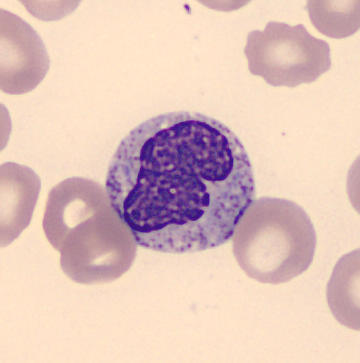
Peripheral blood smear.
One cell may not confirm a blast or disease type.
Classified as a metamyelocyte.